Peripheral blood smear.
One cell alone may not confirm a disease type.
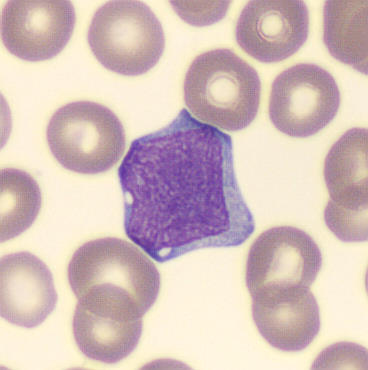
Undifferentiated blast.